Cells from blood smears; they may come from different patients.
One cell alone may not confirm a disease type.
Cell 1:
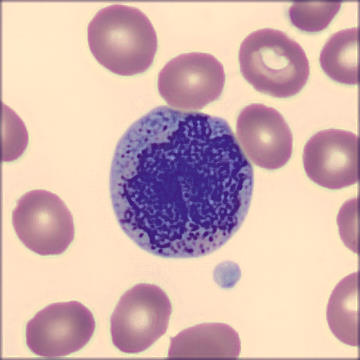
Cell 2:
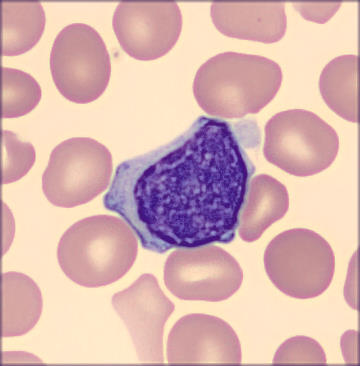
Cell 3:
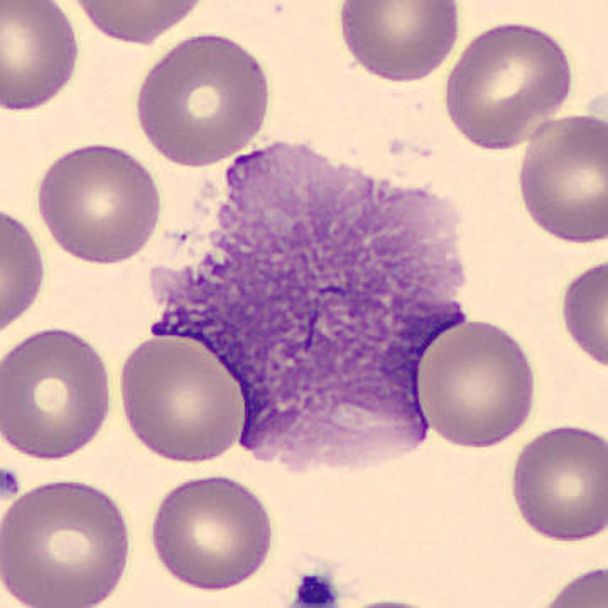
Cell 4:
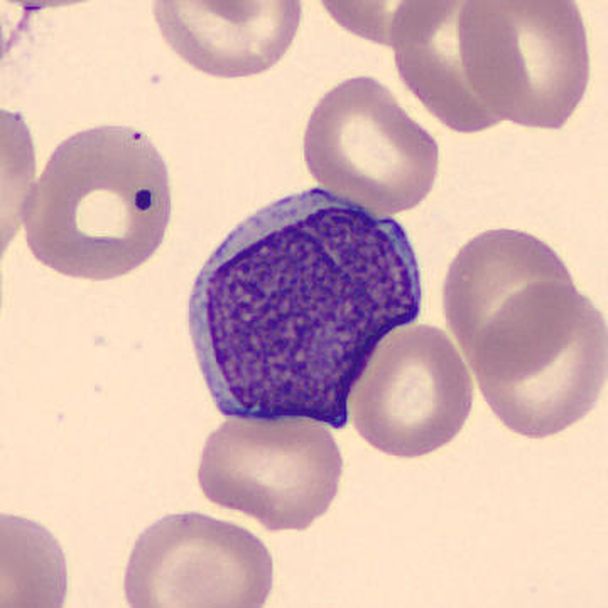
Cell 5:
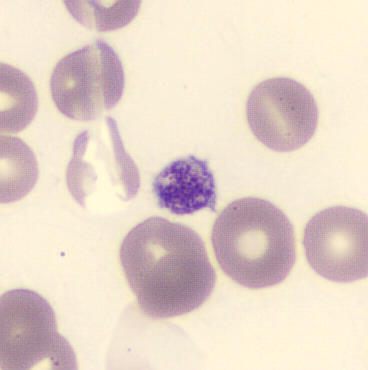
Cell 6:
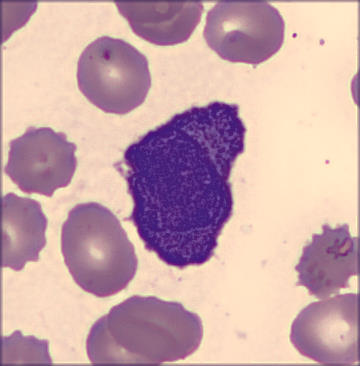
Cell 1: acute promyelocytic leukemia (AML-M3) cell
Cell 2: chronic lymphocytic leukemia cell
Cell 3: lysed cell
Cell 4: myeloblast
Cell 5: giant platelet
Cell 6: acute promyelocytic leukemia (AML-M3) cell